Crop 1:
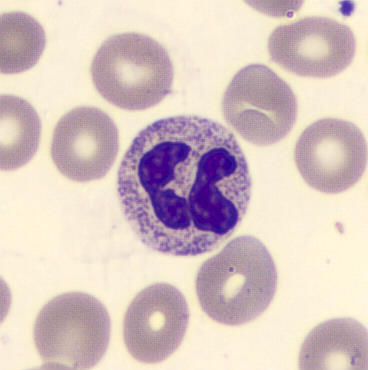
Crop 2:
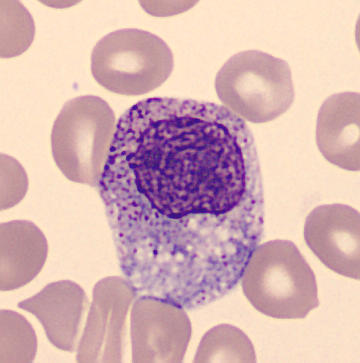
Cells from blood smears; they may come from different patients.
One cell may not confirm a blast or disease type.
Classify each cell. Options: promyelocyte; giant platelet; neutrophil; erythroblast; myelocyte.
Crop 1: neutrophil
Crop 2: myelocyte